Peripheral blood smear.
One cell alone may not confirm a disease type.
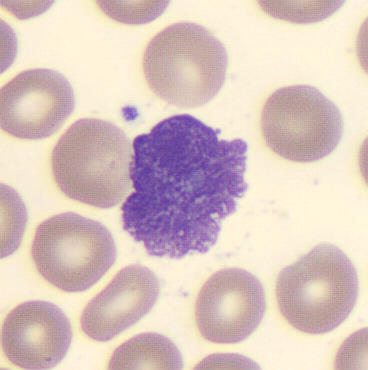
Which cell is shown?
Lysed cell.